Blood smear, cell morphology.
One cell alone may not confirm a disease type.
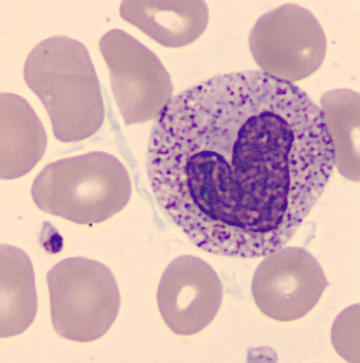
Cell type: metamyelocyte.